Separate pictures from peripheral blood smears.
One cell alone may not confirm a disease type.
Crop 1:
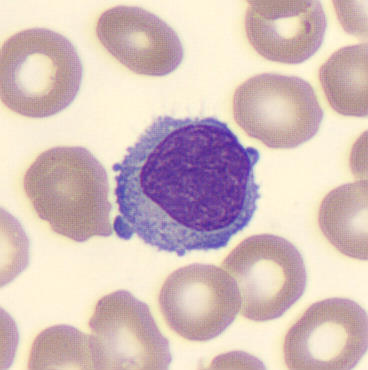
Marginal zone lymphoma cell.
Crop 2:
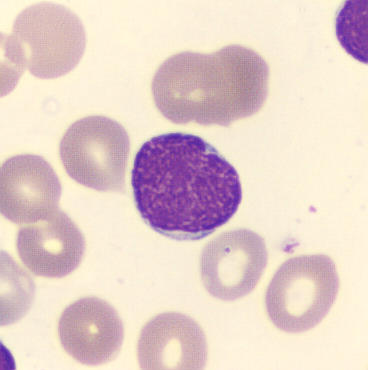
Follicular lymphoma cell.